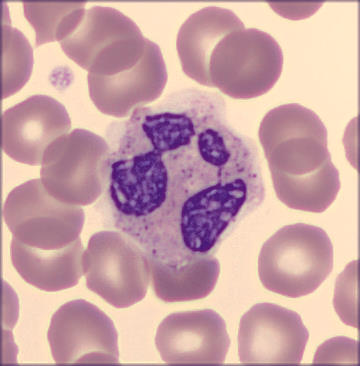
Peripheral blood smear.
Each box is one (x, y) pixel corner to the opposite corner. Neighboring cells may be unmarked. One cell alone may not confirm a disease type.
(107, 86) to (262, 298): neutrophil